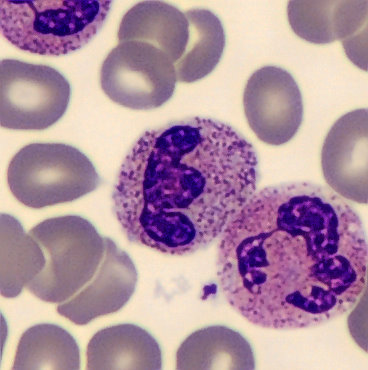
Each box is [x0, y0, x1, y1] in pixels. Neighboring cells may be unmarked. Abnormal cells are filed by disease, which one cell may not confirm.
Blood smear, cell morphology.
Neutrophil: [110, 116, 261, 257]
Neutrophil: [212, 178, 366, 332]